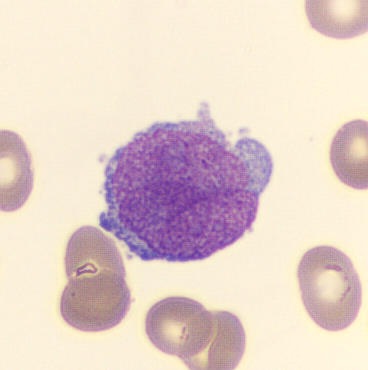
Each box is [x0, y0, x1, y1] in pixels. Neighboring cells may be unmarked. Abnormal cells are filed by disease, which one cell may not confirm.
Blood smear, cell morphology.
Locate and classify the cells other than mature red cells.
Acute promyelocytic leukemia (AML-M3) cell: [97, 107, 274, 268]